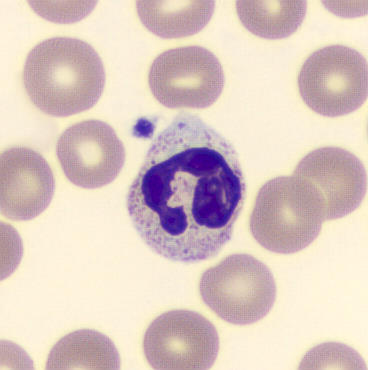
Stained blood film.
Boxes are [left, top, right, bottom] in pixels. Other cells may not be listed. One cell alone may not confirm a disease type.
[126, 115, 248, 266]: neutrophil